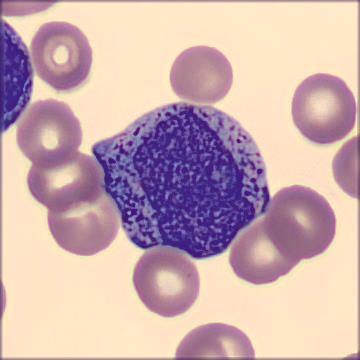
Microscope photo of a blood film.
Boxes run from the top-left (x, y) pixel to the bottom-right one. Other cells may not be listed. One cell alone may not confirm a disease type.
Acute promyelocytic leukemia (AML-M3) cell: (92, 101) to (271, 261)